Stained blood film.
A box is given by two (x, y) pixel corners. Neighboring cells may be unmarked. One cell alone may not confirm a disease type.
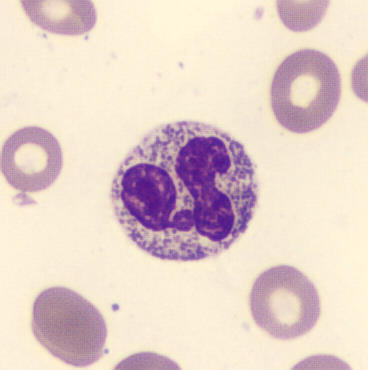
(108, 117)-(261, 265): neutrophil